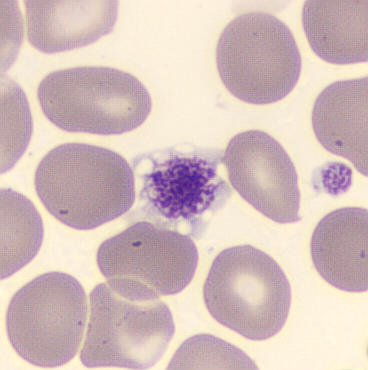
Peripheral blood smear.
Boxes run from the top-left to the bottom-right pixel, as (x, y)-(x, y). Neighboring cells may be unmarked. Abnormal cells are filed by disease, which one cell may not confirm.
(126, 140)-(233, 224): giant platelet